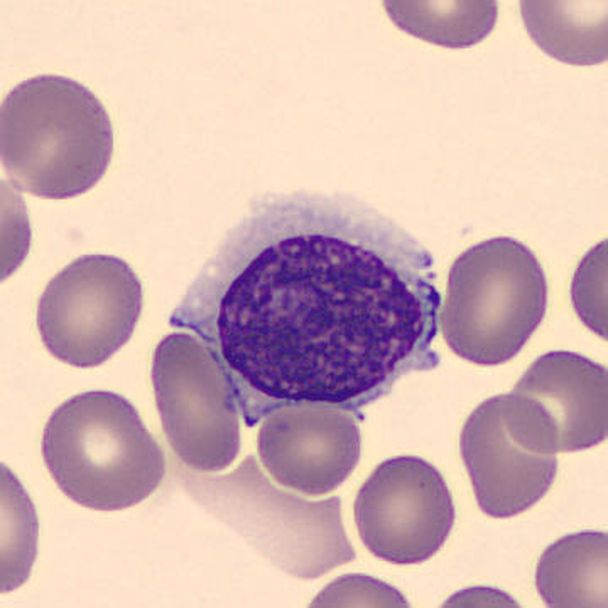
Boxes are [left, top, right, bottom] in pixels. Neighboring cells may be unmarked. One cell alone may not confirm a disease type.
Microscope photo of a blood film.
Marginal zone lymphoma cell: [169, 194, 445, 426]